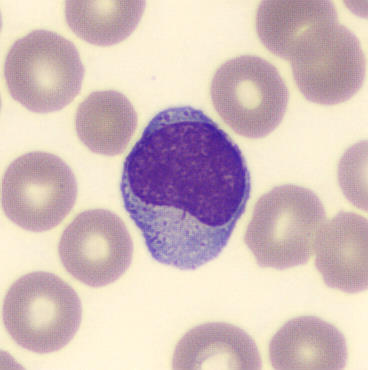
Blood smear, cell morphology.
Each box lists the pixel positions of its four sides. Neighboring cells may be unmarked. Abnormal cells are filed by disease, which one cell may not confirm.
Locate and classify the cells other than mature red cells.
Hyperbasophilic/activated lymphocyte: left=118, top=104, right=256, bottom=271